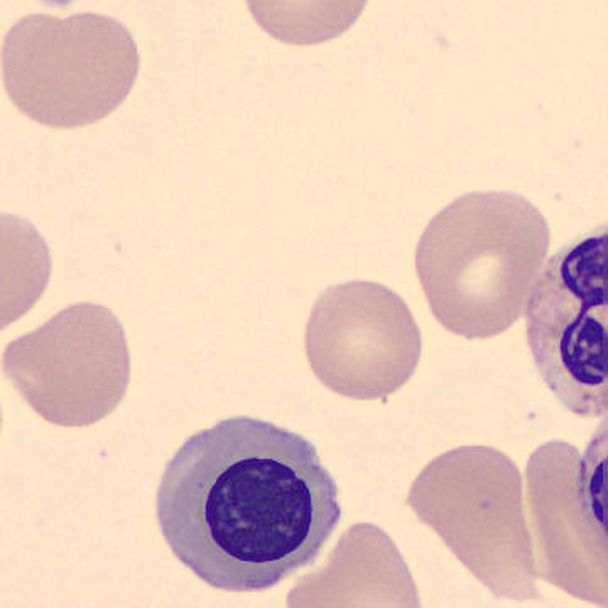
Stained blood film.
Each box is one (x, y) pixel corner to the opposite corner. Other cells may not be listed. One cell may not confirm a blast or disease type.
(156, 411) to (341, 594): erythroblast